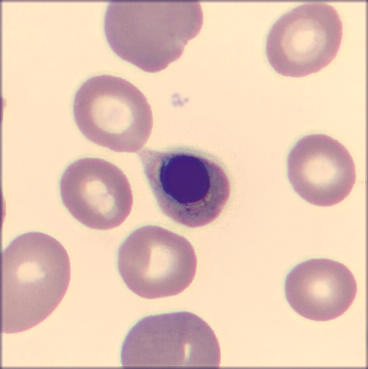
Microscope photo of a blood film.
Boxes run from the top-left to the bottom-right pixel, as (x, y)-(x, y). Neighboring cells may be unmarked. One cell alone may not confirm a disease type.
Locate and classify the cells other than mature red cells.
Erythroblast: (145, 144)-(230, 228)